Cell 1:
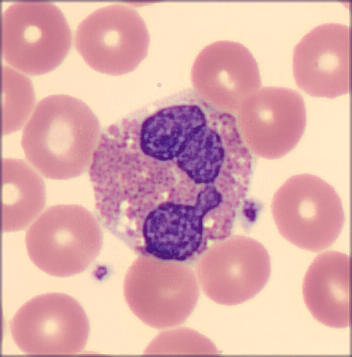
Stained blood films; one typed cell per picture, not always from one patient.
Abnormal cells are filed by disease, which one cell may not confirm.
Eosinophil.
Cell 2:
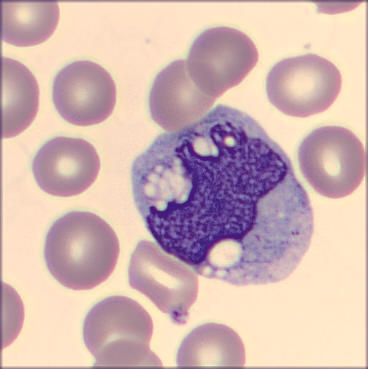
Monocyte.
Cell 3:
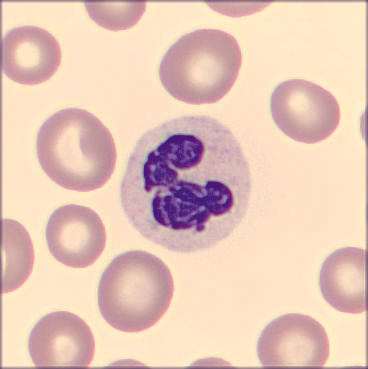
Neutrophil.